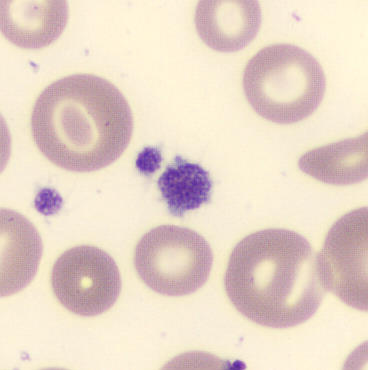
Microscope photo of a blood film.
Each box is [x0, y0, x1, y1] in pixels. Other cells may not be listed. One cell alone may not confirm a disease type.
[155, 156, 216, 217]: giant platelet